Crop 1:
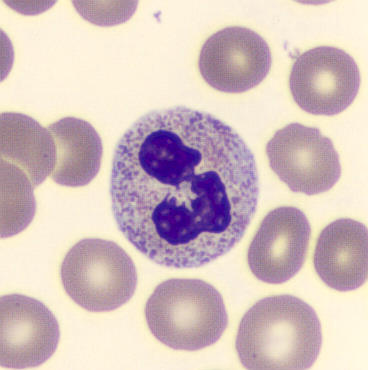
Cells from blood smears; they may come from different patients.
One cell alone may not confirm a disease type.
Neutrophil.
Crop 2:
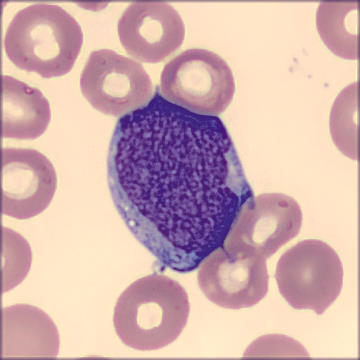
Undifferentiated blast.
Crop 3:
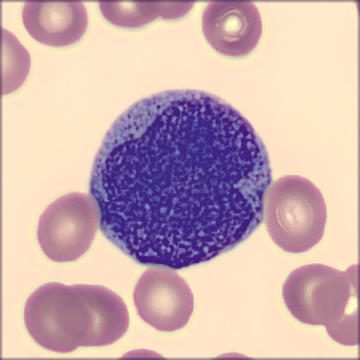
Acute promyelocytic leukemia (AML-M3) cell.
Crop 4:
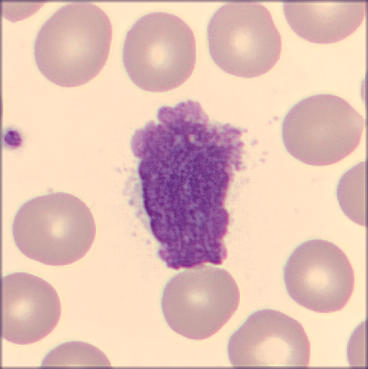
Lysed cell.